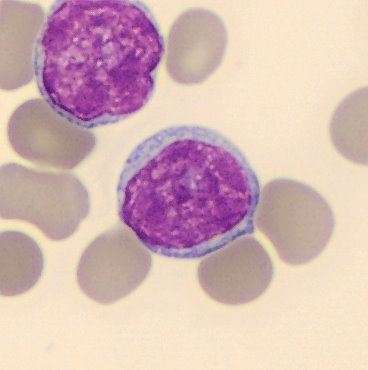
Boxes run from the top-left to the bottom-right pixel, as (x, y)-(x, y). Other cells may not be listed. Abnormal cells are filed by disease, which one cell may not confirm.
Microscope photo of a blood film.
(34, 0)-(165, 130): chronic lymphocytic leukemia cell
(115, 120)-(262, 262): chronic lymphocytic leukemia cell